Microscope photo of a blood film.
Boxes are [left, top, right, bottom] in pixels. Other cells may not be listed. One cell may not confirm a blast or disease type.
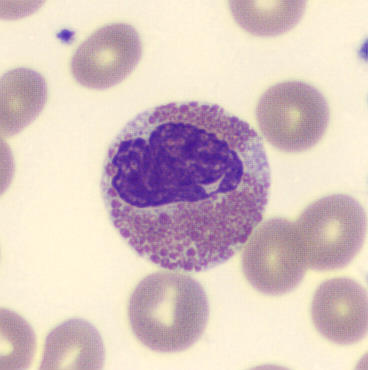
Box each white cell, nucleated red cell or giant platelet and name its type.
Eosinophil: [96, 98, 274, 275]